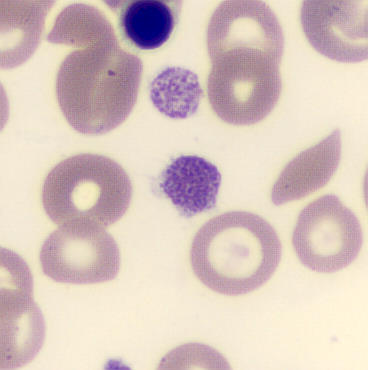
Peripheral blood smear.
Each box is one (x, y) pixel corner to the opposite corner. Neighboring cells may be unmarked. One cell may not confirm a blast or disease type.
Erythroblast: (124, 0) to (172, 53)
Giant platelet: (149, 53) to (197, 116)
Giant platelet: (157, 154) to (222, 217)
3 cells are marked: giant platelet (2) and erythroblast (1).